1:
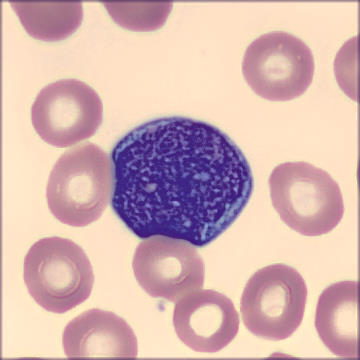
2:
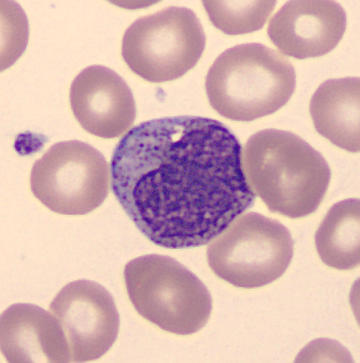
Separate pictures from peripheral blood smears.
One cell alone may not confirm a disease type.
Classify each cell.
1: undifferentiated blast
2: myelocyte